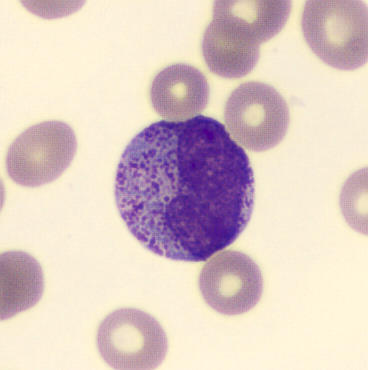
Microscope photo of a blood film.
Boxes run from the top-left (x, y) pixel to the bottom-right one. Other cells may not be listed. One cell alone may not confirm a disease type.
Metamyelocyte: (111, 114) to (258, 265)